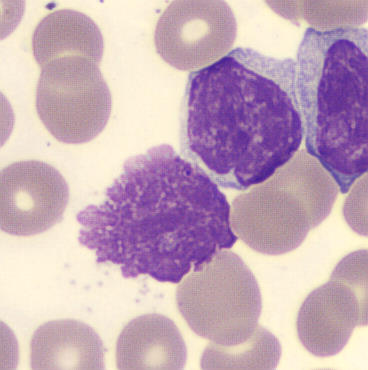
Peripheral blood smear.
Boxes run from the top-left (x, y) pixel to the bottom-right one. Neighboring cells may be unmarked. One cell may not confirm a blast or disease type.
Lysed cell: (76, 144) to (236, 285)
Chronic lymphocytic leukemia cell: (176, 34) to (302, 177)